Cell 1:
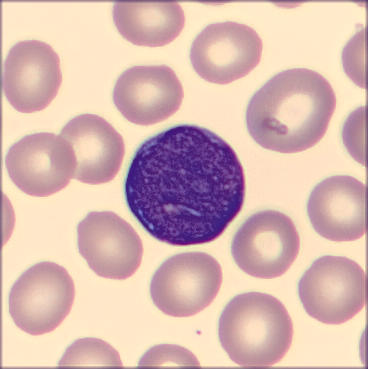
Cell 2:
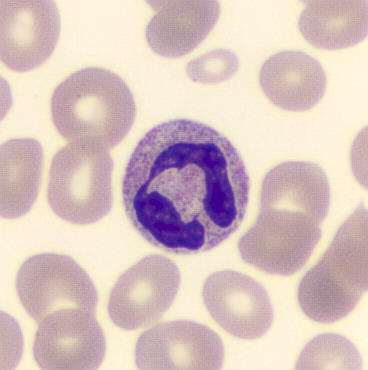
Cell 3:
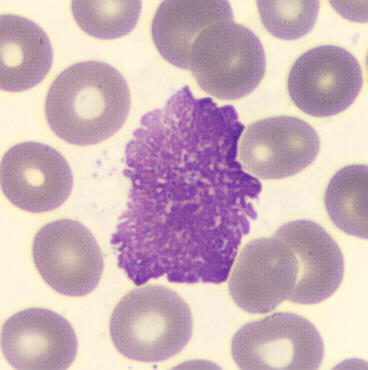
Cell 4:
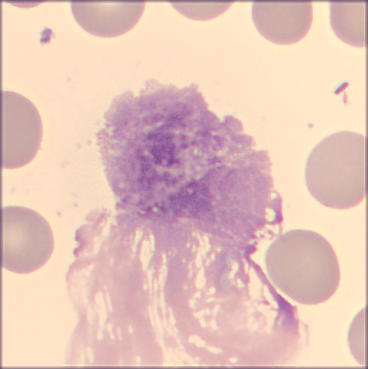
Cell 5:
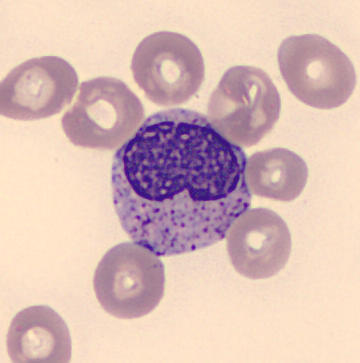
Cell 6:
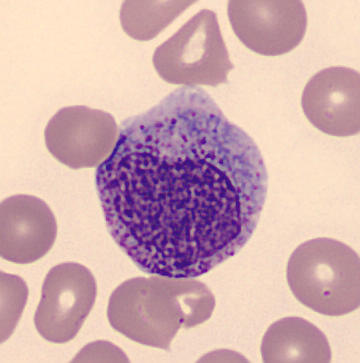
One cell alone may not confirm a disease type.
Cells from blood smears; they may come from different patients.
Cell 1: lymphoblast
Cell 2: neutrophil
Cell 3: lysed cell
Cell 4: lysed cell
Cell 5: metamyelocyte
Cell 6: promyelocyte